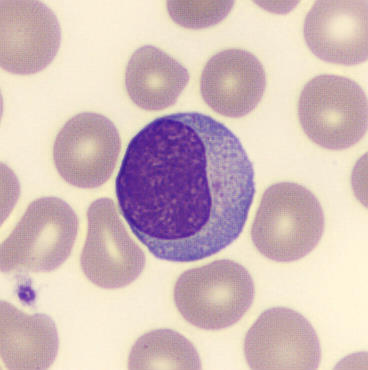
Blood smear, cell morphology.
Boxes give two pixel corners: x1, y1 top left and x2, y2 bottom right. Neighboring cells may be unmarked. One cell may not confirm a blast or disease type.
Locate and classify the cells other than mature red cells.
Hyperbasophilic/activated lymphocyte: x1=114 y1=110 x2=258 y2=264